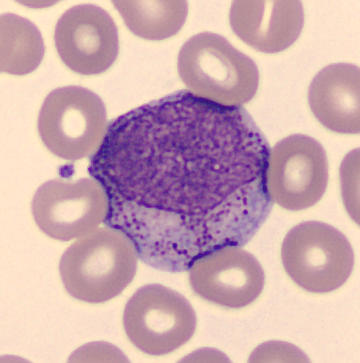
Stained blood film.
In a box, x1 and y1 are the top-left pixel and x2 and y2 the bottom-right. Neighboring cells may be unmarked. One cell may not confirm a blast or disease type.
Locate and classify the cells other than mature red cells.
Promyelocyte: x1=85 y1=86 x2=276 y2=275